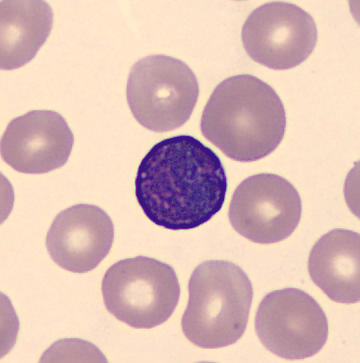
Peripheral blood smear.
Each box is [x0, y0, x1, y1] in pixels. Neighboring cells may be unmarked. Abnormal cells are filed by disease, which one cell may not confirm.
Lymphoblast: [132, 133, 227, 232]